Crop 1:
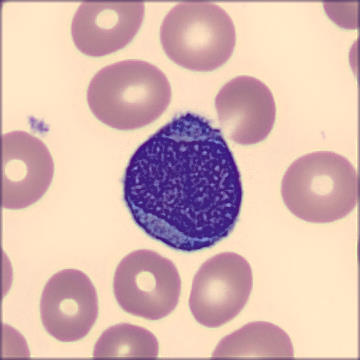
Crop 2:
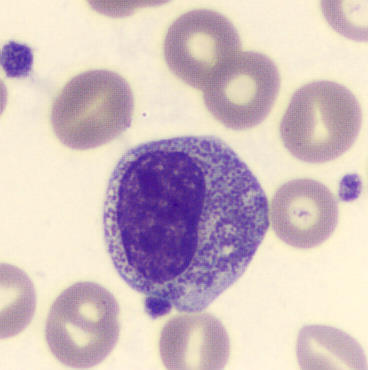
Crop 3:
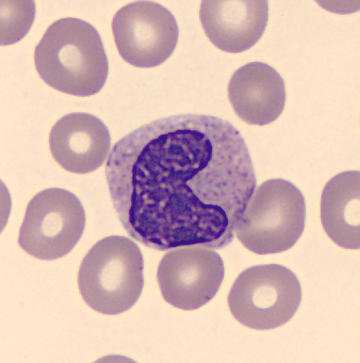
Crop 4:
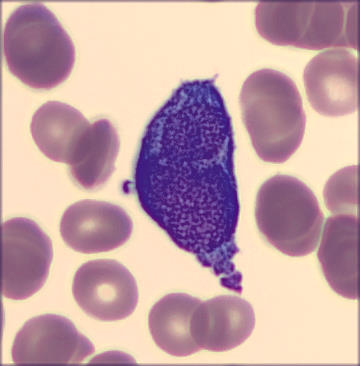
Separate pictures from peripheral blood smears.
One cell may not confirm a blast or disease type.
Crop 1: acute promyelocytic leukemia (AML-M3) cell
Crop 2: promyelocyte
Crop 3: metamyelocyte
Crop 4: acute promyelocytic leukemia (AML-M3) cell